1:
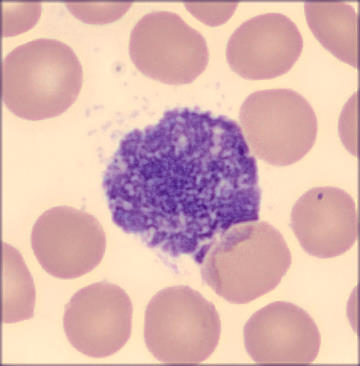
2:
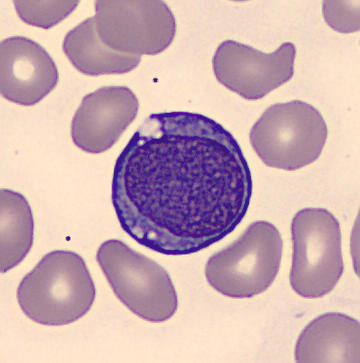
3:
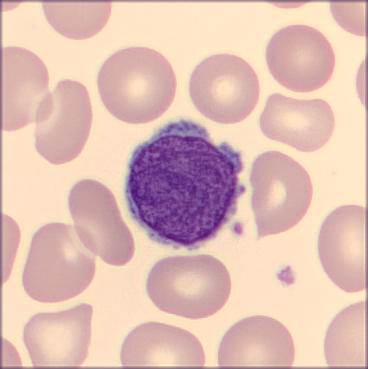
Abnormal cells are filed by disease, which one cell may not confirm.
Stained blood films; one typed cell per picture, not always from one patient.
1: lysed cell
2: myeloblast
3: Sézary cell